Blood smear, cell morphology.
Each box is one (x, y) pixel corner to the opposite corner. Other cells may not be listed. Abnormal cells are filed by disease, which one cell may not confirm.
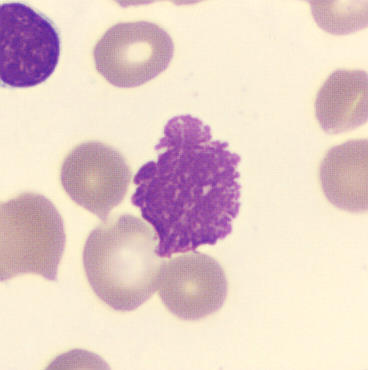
Lysed cell: (129, 114) to (245, 258)